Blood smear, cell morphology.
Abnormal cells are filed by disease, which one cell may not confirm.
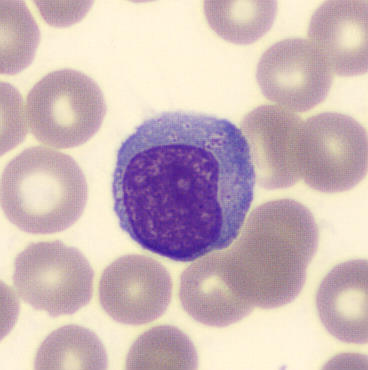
Cell type: hyperbasophilic/activated lymphocyte.